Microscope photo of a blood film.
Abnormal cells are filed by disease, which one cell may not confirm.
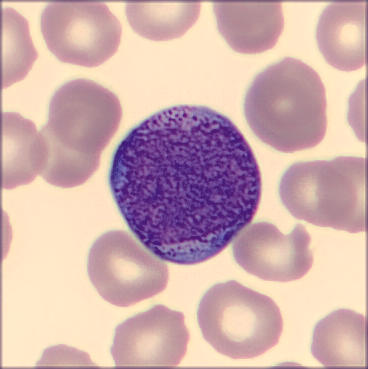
The cell is a myeloblast.